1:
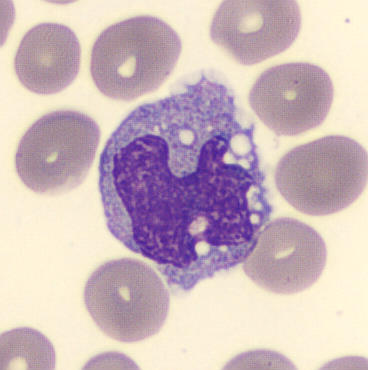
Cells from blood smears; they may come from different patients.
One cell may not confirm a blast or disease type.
Monocyte.
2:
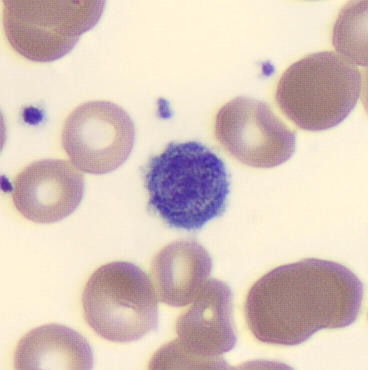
Giant platelet.
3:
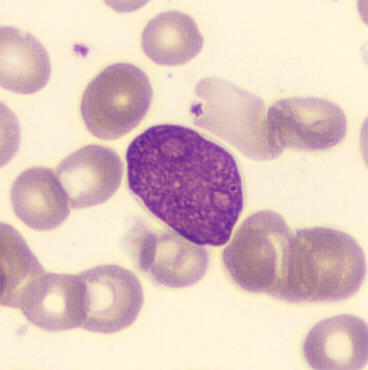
Lymphoblast.
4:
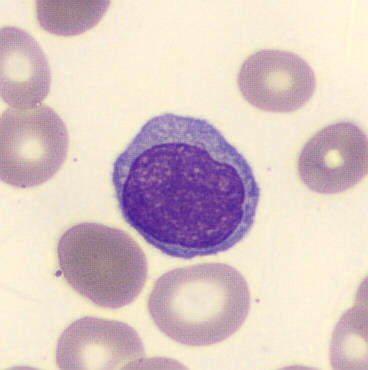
Hyperbasophilic/activated lymphocyte.
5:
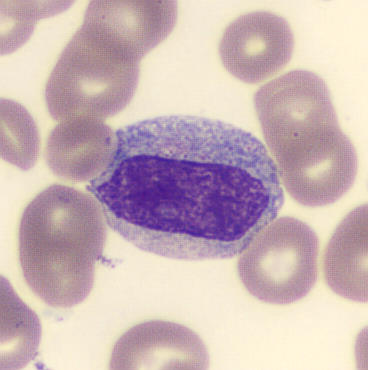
Myelocyte.
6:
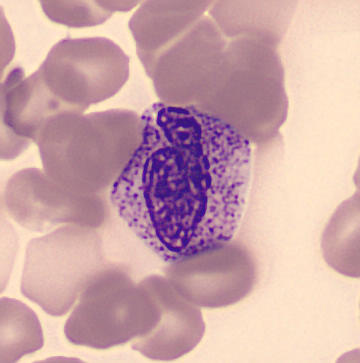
Metamyelocyte.